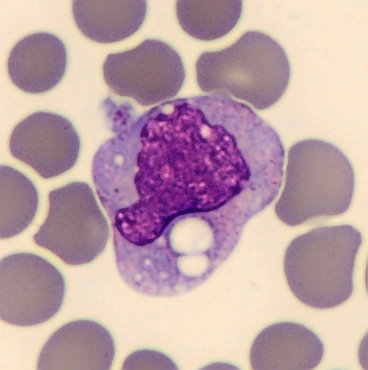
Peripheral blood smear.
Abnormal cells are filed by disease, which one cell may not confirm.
Monocyte.